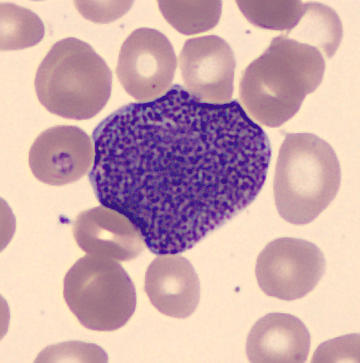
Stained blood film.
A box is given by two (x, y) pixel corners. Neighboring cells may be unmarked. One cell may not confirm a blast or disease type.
Promyelocyte: (88, 83)-(269, 256)